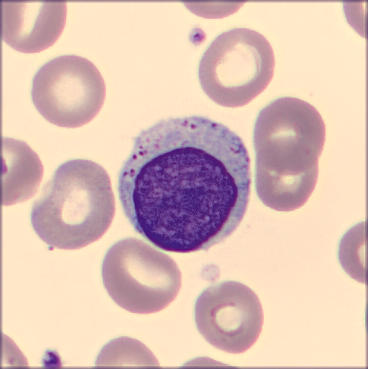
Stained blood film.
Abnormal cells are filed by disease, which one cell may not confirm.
Classified as a large granular lymphocyte.